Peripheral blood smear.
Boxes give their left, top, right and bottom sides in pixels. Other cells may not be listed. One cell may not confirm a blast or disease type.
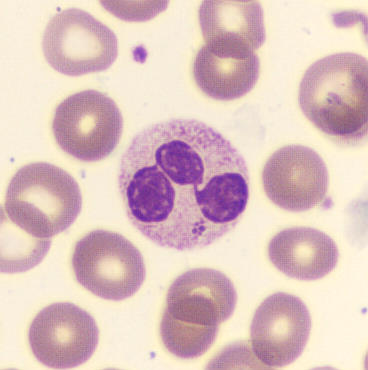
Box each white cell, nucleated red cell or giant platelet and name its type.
Neutrophil: left=117, top=113, right=251, bottom=255